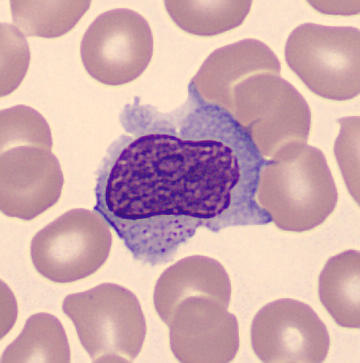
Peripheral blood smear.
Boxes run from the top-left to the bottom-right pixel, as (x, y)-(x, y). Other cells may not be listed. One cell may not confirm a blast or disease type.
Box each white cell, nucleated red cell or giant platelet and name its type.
Large granular lymphocyte: (90, 99)-(269, 267)